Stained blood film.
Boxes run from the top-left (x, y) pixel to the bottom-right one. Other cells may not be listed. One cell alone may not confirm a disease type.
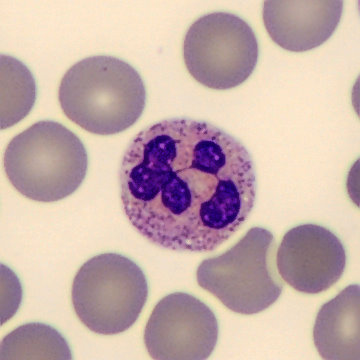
Neutrophil: (115, 115) to (259, 255)